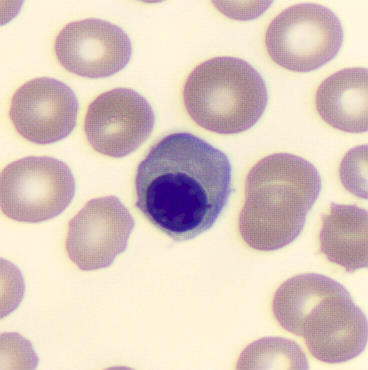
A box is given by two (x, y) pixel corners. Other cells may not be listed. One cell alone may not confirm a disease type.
Stained blood film.
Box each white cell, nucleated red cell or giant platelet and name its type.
Erythroblast: (133, 129)-(235, 242)